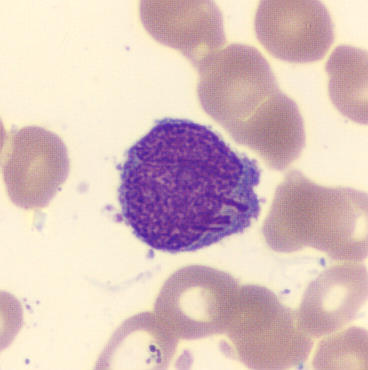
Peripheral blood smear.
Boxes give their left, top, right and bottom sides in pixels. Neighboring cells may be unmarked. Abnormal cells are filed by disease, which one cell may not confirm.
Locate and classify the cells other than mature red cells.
Acute promyelocytic leukemia (AML-M3) cell: left=114, top=116, right=263, bottom=257